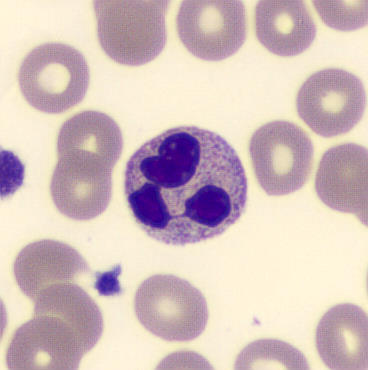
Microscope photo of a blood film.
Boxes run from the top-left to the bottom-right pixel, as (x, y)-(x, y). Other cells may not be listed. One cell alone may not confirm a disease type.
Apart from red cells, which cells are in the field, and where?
Neutrophil: (123, 122)-(249, 248)